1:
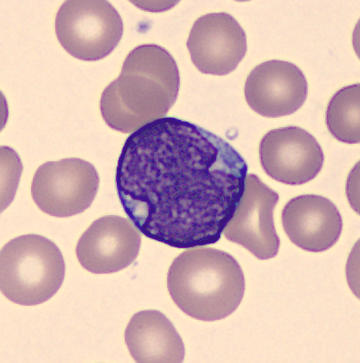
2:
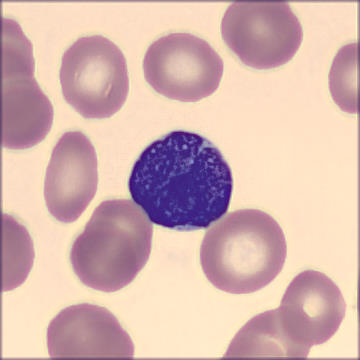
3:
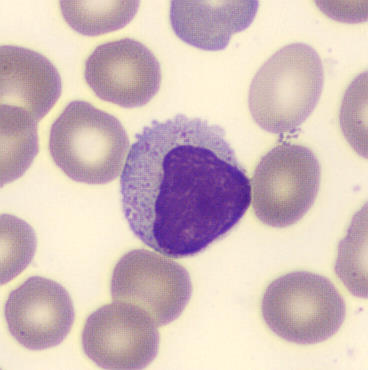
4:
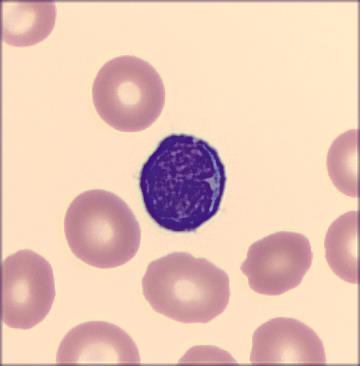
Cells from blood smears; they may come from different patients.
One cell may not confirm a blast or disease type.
1: lymphoblast
2: undifferentiated blast
3: large granular lymphocyte
4: lymphocyte